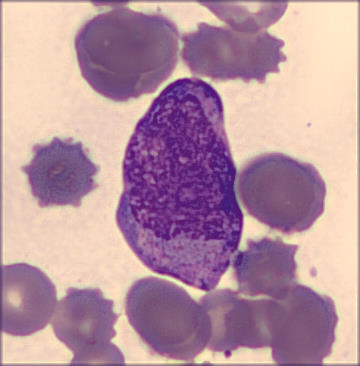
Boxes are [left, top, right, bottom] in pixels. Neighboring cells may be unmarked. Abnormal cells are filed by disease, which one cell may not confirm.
Stained blood film.
Acute promyelocytic leukemia (AML-M3) cell: [113, 77, 244, 292]